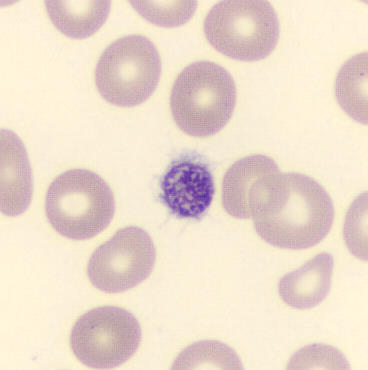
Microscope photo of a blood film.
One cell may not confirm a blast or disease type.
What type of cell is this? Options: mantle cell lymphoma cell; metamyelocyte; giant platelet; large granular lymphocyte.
This is a giant platelet.